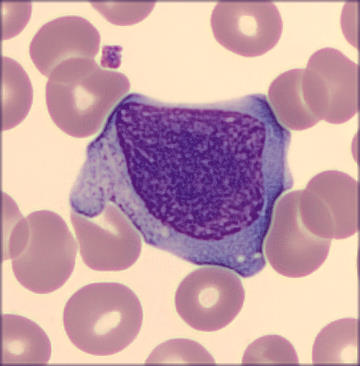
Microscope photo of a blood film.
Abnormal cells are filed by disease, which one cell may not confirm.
The cell is a hyperbasophilic/activated lymphocyte.